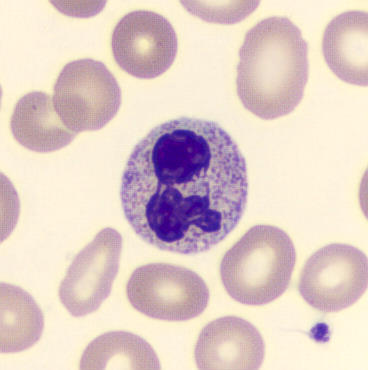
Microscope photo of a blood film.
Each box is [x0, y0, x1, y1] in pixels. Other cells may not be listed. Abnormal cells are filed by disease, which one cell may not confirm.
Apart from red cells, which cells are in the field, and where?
Neutrophil: [117, 115, 252, 258]